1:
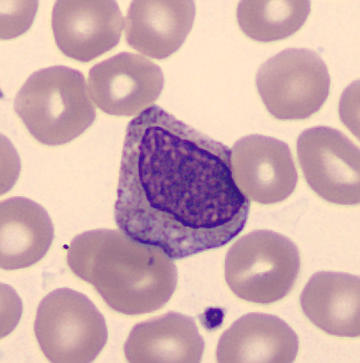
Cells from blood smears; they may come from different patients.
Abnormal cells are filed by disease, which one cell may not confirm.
Myelocyte.
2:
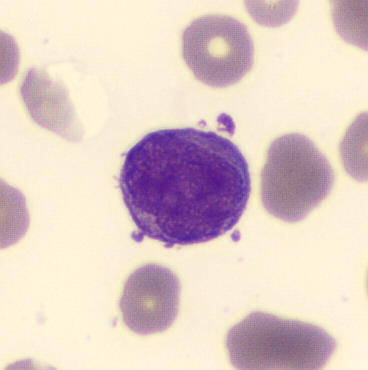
Acute promyelocytic leukemia (AML-M3) cell.